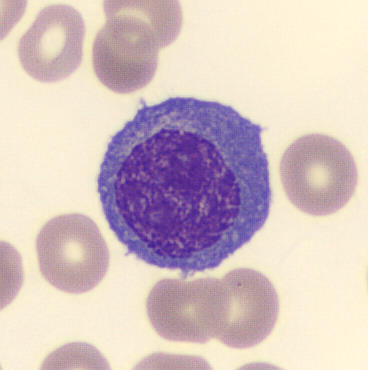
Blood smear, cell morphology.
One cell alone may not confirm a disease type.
The cell is a hyperbasophilic/activated lymphocyte.